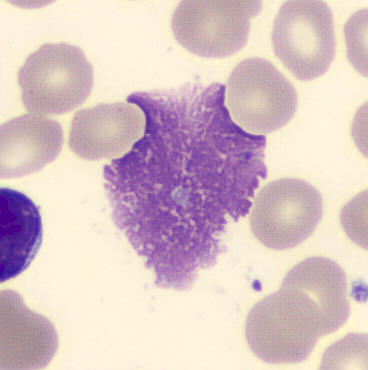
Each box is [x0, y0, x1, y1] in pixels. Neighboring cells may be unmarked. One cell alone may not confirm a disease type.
Blood smear, cell morphology.
Lysed cell: [103, 83, 268, 292]